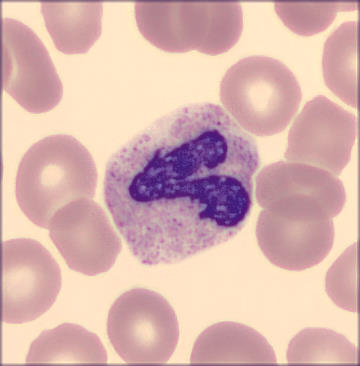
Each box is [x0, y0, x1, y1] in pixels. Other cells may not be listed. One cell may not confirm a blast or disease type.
Peripheral blood smear.
[102, 102, 260, 267]: neutrophil